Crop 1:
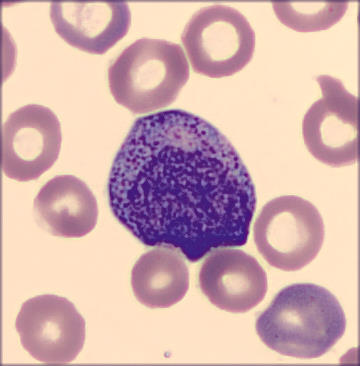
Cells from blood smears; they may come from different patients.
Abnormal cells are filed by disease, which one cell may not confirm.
Myelocyte.
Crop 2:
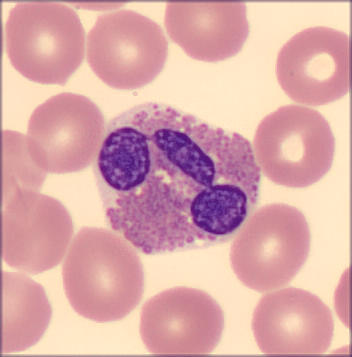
Eosinophil.
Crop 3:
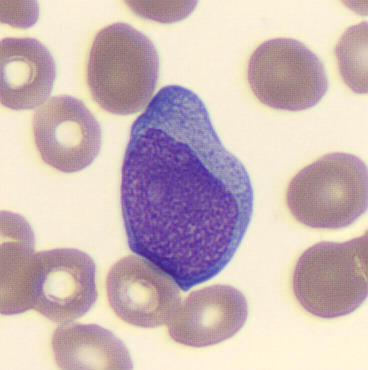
Undifferentiated blast.